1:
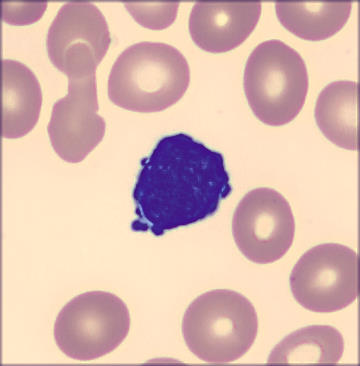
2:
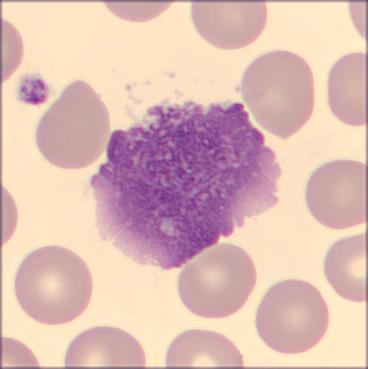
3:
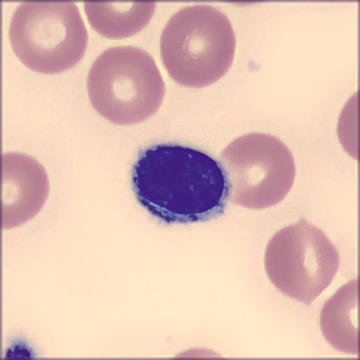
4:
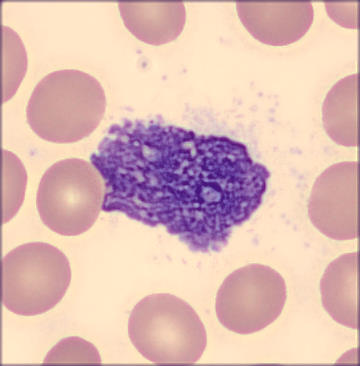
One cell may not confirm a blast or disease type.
Cells from blood smears; they may come from different patients.
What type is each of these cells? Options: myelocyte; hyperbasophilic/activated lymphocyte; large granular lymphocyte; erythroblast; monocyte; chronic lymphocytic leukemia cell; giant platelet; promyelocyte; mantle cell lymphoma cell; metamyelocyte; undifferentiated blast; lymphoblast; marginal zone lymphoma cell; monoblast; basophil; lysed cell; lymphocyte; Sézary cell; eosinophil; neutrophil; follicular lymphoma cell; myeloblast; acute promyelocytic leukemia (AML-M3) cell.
1: lymphocyte
2: lysed cell
3: chronic lymphocytic leukemia cell
4: lysed cell